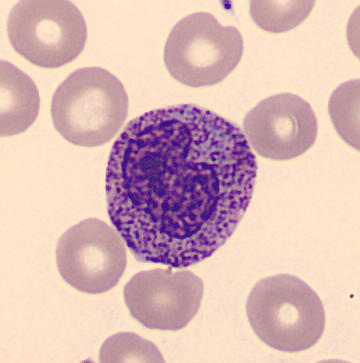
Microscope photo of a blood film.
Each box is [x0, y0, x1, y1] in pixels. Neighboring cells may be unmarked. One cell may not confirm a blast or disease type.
Metamyelocyte: [103, 101, 258, 269]